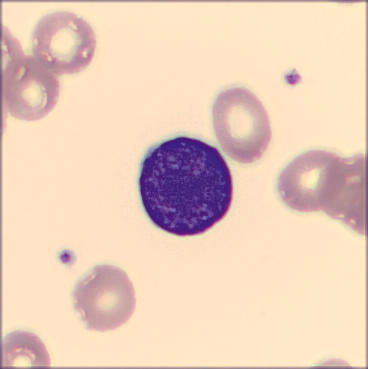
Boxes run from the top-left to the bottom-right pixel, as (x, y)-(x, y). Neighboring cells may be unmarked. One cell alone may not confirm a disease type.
Microscope photo of a blood film.
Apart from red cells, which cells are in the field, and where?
Lymphoblast: (134, 133)-(233, 238)